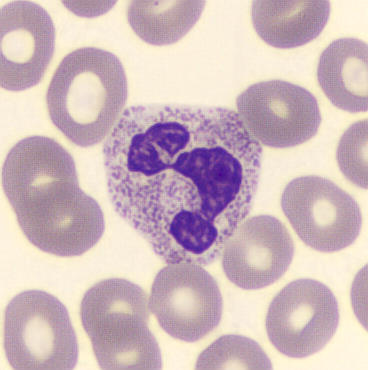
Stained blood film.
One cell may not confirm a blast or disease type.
Neutrophil.